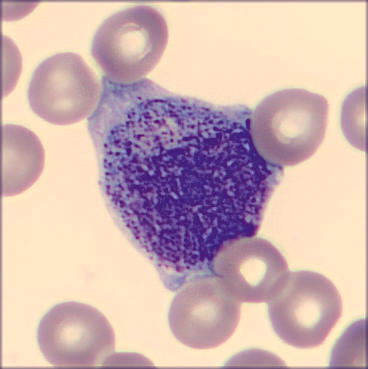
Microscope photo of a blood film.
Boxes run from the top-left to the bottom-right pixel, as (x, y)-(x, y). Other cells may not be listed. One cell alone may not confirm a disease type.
Promyelocyte: (89, 71)-(282, 290)